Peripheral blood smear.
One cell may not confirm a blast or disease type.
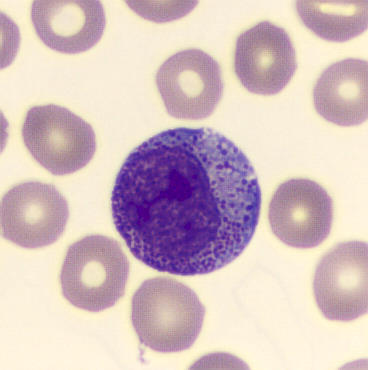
The cell is a promyelocyte.